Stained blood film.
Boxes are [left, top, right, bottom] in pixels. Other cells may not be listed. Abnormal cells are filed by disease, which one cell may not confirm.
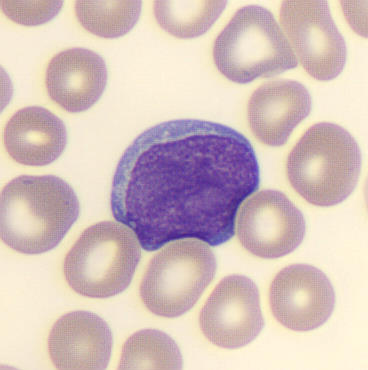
[108, 113, 262, 253]: undifferentiated blast